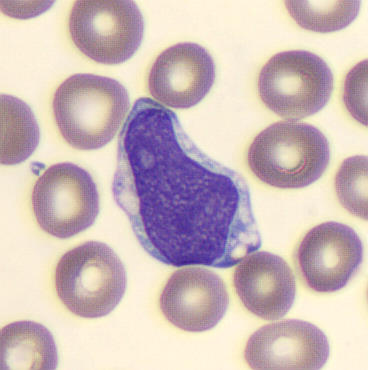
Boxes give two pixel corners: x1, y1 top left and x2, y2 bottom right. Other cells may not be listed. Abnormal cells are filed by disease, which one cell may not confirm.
Blood smear, cell morphology.
Myeloblast: x1=110 y1=95 x2=260 y2=270